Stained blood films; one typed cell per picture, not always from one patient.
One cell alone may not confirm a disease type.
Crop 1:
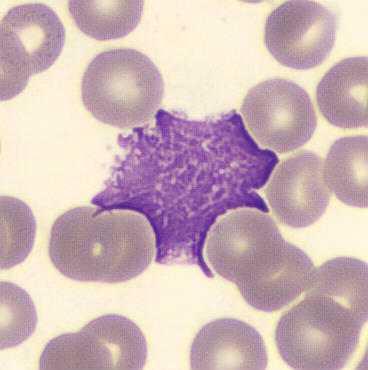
Lysed cell.
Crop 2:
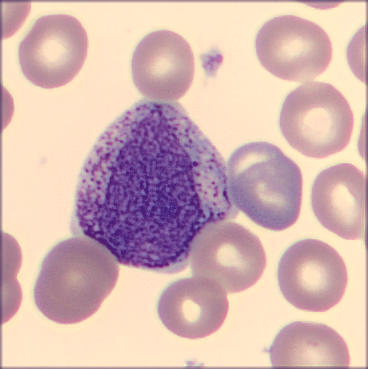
Myelocyte.